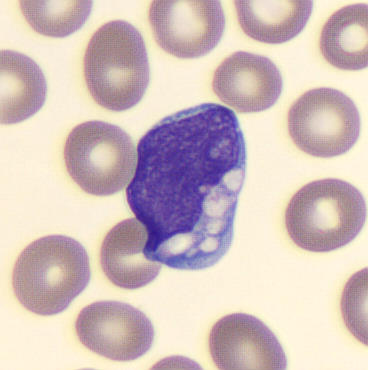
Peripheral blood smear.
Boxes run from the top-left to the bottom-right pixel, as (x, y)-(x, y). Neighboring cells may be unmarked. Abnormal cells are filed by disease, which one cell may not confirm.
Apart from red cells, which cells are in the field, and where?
Myeloblast: (124, 100)-(253, 272)